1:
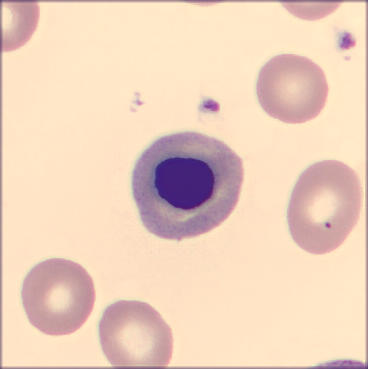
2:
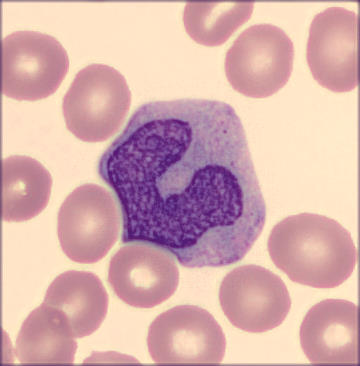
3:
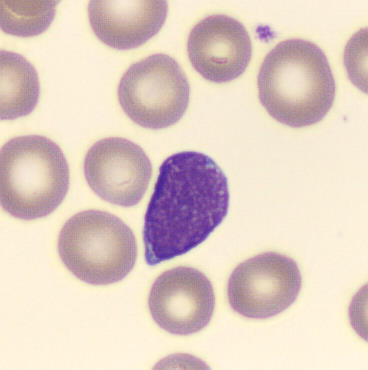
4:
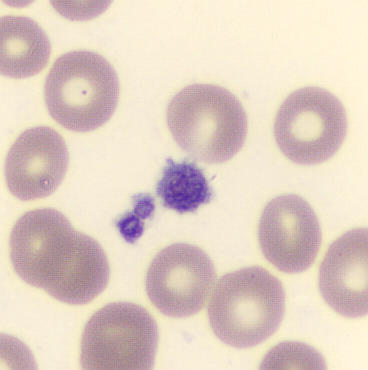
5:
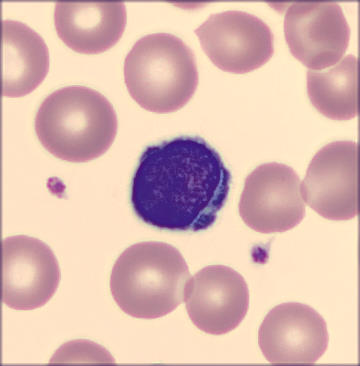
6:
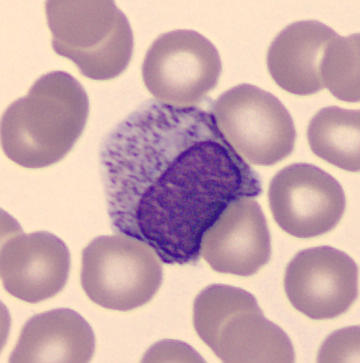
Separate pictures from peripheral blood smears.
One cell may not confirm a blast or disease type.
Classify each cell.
1: erythroblast
2: monocyte
3: lymphoblast
4: giant platelet
5: lymphocyte
6: myelocyte